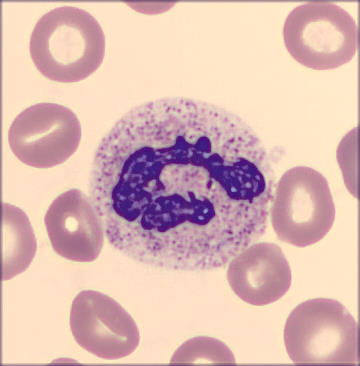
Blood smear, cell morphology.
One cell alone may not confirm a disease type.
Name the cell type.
This is a neutrophil.